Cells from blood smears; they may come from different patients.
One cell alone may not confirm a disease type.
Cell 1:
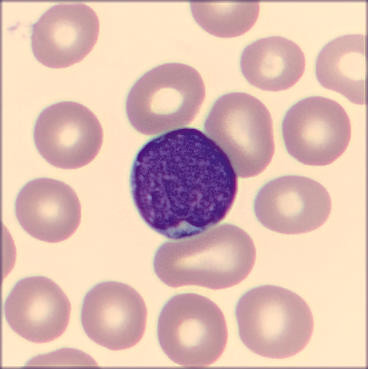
Lymphoblast.
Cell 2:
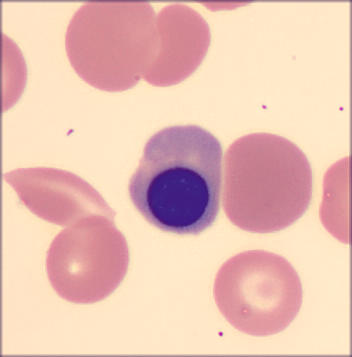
Erythroblast.
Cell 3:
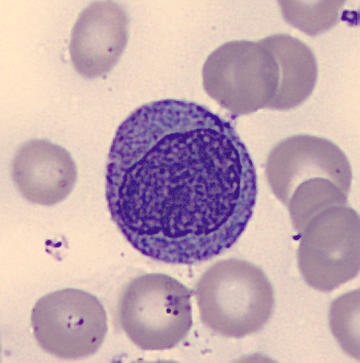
Monoblast.
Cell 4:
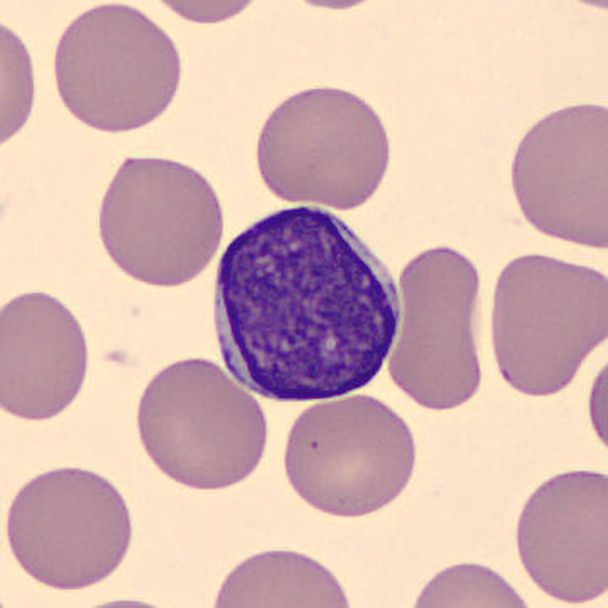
Chronic lymphocytic leukemia cell.